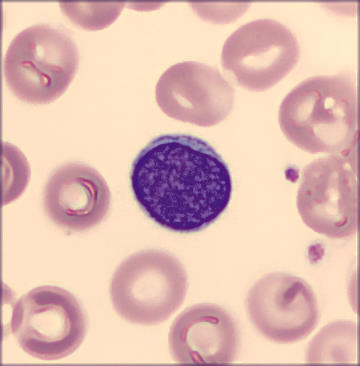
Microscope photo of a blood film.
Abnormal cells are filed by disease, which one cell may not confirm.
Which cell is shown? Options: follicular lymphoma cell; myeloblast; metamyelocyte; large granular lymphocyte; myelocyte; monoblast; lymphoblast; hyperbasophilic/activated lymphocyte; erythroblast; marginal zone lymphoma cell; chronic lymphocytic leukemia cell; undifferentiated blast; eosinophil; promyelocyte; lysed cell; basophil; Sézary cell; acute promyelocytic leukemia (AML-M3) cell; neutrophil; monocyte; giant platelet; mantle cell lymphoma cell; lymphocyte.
This is a lymphocyte.